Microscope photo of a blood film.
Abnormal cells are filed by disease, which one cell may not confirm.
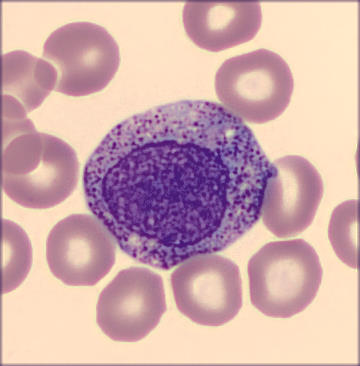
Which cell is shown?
Myelocyte.